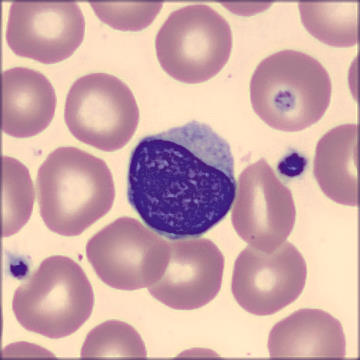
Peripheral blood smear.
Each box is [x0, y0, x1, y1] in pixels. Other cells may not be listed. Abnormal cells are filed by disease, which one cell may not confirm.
[126, 120, 236, 237]: chronic lymphocytic leukemia cell